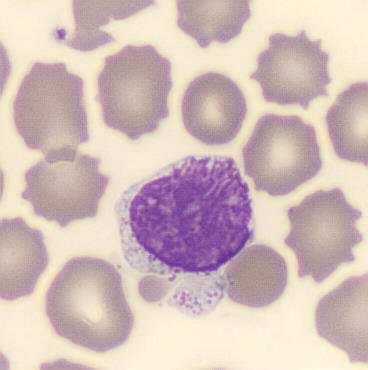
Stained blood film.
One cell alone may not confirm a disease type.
Classified as a large granular lymphocyte.